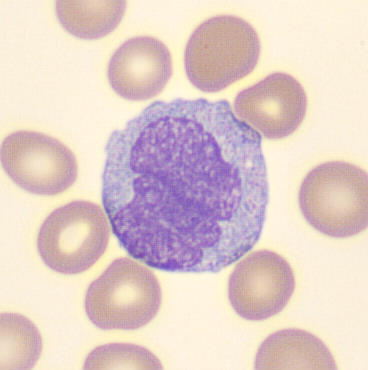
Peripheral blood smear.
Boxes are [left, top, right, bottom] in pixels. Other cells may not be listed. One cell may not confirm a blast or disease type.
Monocyte: [93, 90, 271, 277]